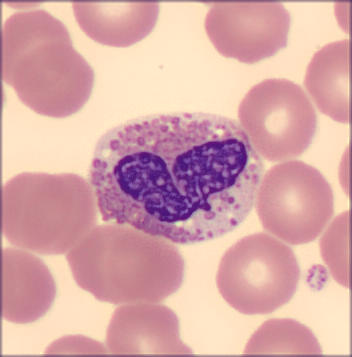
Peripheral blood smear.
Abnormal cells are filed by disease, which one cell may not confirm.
Classified as an eosinophil.